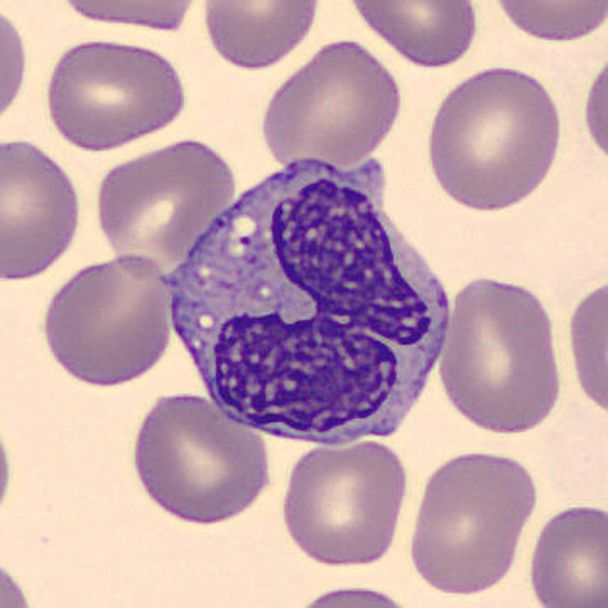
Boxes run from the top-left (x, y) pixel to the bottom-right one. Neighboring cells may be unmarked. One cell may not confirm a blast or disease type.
Peripheral blood smear.
(169, 151) to (452, 450): monocyte